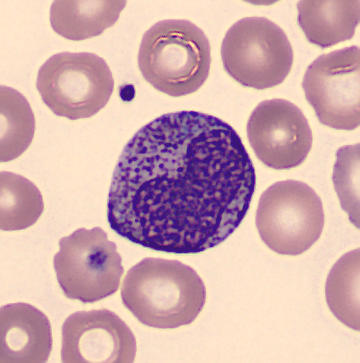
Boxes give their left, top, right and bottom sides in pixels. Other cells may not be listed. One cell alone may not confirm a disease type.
Microscope photo of a blood film.
left=104, top=109, right=257, bottom=256: metamyelocyte